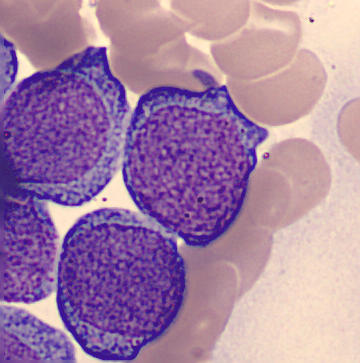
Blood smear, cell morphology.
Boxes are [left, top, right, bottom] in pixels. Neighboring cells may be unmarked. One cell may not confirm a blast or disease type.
Monoblast: [0, 8, 18, 127]
Monoblast: [0, 48, 129, 208]
Monoblast: [56, 219, 193, 344]
Monoblast: [120, 67, 266, 247]
4 cells are marked: monoblast (4).